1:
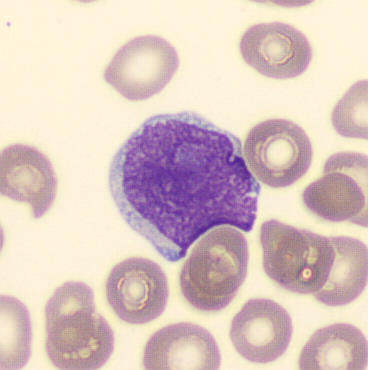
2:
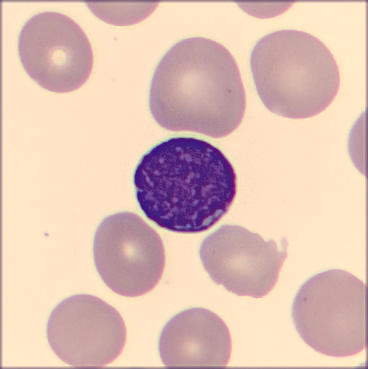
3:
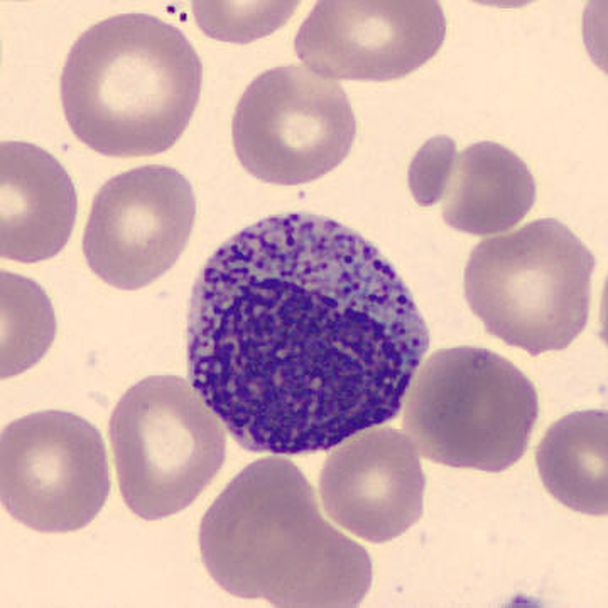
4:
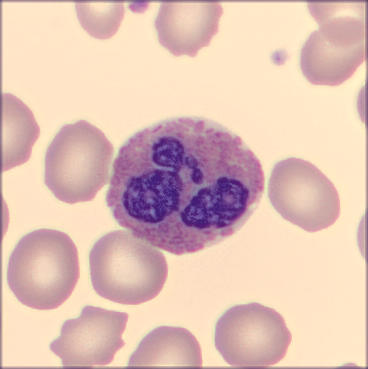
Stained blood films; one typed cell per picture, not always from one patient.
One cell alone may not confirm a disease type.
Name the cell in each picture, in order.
1: undifferentiated blast
2: lymphoblast
3: myelocyte
4: eosinophil